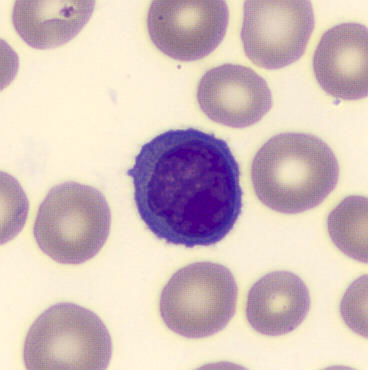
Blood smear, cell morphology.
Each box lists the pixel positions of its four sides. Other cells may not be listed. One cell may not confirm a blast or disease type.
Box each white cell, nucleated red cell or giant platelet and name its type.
Lymphocyte: left=127, top=124, right=245, bottom=250